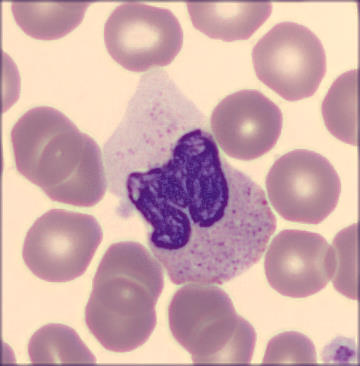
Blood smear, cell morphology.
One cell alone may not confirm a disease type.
Classified as a neutrophil.